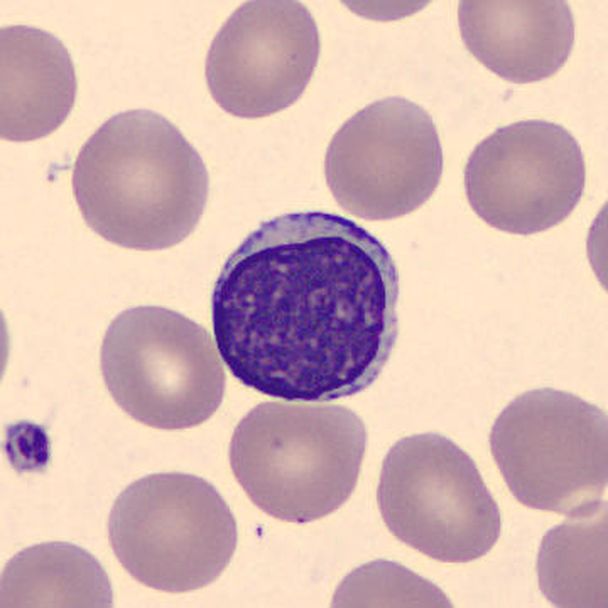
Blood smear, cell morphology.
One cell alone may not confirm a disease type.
The cell is a lymphocyte.